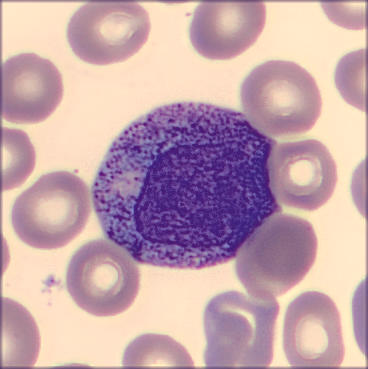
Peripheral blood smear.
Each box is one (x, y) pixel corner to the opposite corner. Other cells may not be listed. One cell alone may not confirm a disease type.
Promyelocyte: (88, 100) to (275, 271)